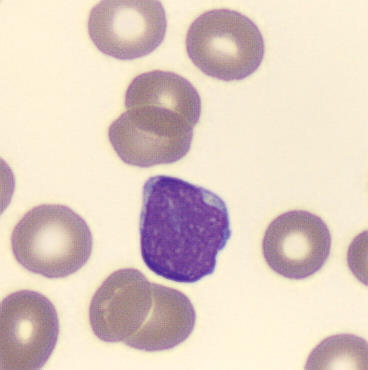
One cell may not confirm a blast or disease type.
Peripheral blood smear.
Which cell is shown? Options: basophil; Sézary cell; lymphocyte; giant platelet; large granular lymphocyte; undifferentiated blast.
The cell is an undifferentiated blast.